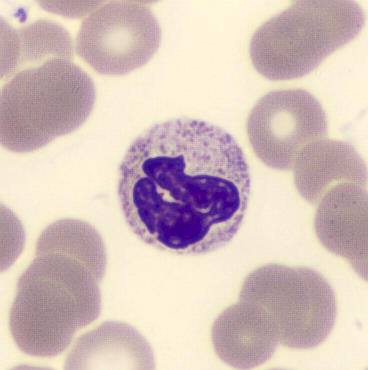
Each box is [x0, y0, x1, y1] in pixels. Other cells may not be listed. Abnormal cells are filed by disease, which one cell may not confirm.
Microscope photo of a blood film.
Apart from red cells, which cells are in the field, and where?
Neutrophil: [115, 115, 254, 259]